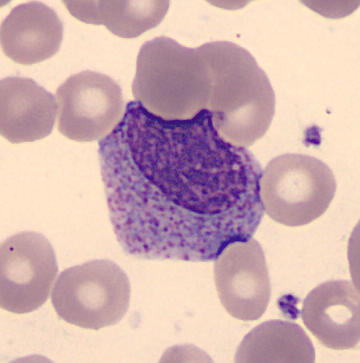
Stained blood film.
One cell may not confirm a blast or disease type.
Promyelocyte.